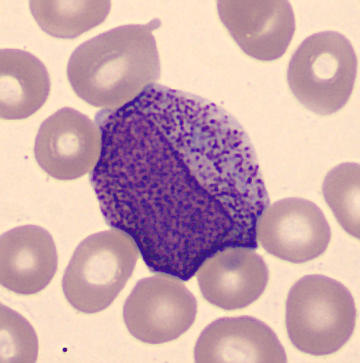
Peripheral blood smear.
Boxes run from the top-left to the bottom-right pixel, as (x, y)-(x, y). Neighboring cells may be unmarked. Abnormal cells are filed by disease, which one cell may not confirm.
(86, 81)-(266, 281): promyelocyte